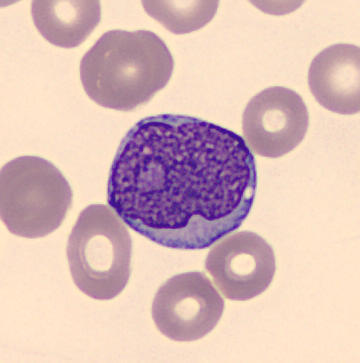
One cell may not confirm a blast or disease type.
Peripheral blood smear.
Myeloblast.